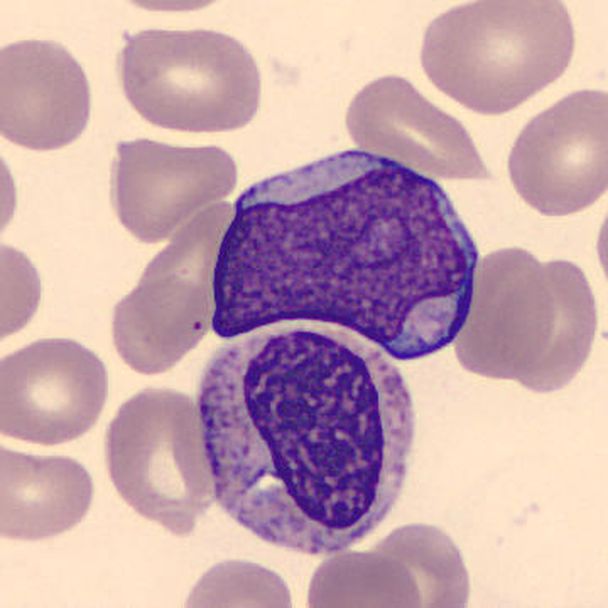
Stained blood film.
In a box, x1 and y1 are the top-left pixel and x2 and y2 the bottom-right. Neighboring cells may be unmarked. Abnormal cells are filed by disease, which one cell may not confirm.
x1=188 y1=131 x2=492 y2=339: myeloblast
x1=195 y1=320 x2=419 y2=555: myelocyte